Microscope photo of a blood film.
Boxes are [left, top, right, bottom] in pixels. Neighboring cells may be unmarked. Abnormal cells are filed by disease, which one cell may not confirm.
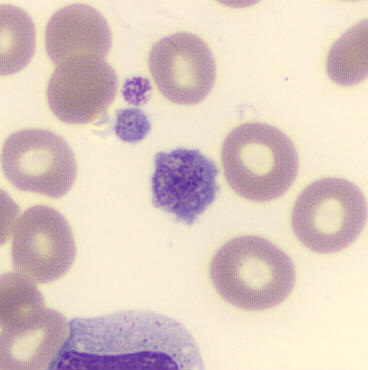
[149, 144, 219, 225]: giant platelet